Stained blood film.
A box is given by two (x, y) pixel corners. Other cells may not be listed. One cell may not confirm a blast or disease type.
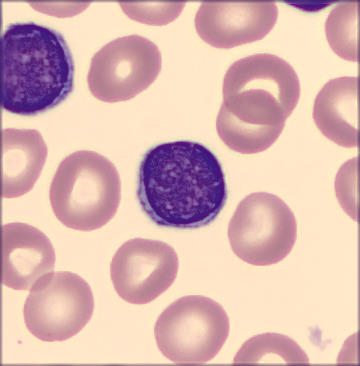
Chronic lymphocytic leukemia cell: (135, 137)-(229, 231)
Chronic lymphocytic leukemia cell: (258, 0)-(353, 12)